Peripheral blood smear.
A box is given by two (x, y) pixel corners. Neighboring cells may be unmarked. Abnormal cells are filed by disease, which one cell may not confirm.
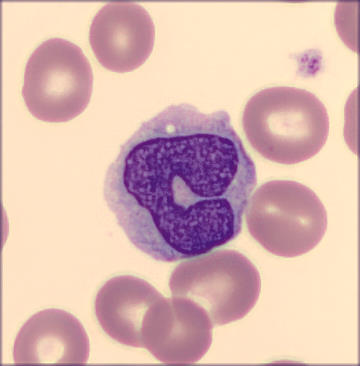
(101, 103)-(254, 263): monocyte